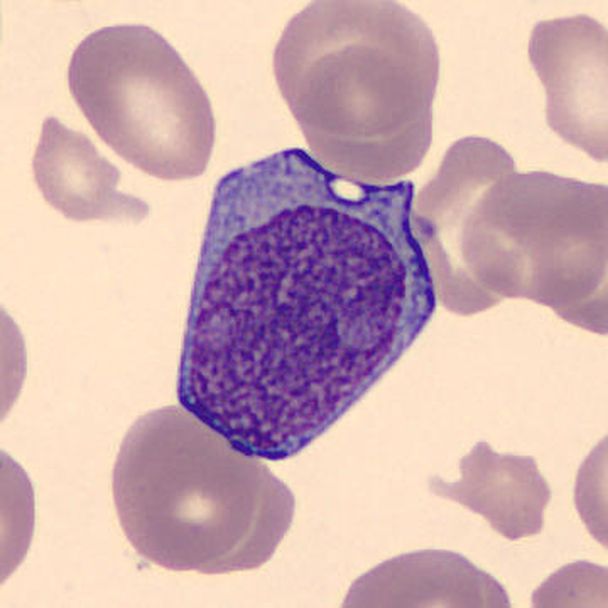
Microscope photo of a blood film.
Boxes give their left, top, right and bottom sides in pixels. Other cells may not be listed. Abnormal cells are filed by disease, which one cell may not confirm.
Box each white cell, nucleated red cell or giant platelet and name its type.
Myeloblast: left=176, top=146, right=436, bottom=464